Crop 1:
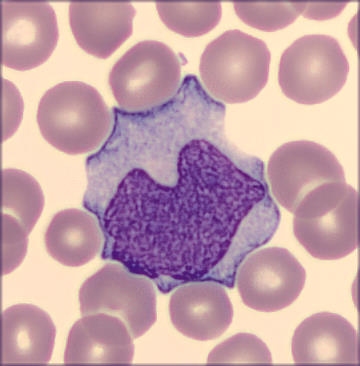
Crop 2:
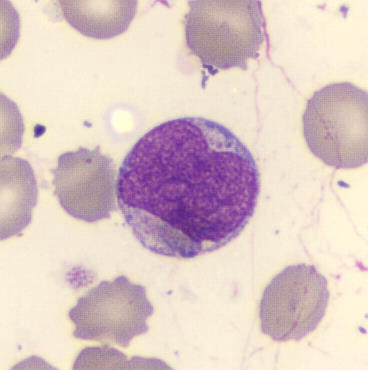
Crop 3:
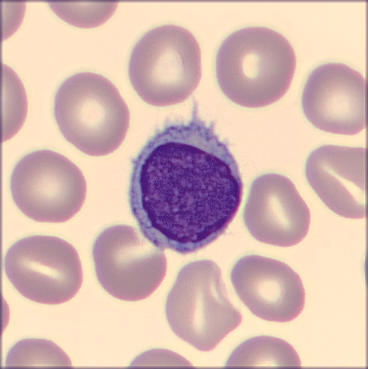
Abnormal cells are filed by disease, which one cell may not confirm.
Stained blood films; one typed cell per picture, not always from one patient.
Crop 1: monocyte
Crop 2: monoblast
Crop 3: marginal zone lymphoma cell